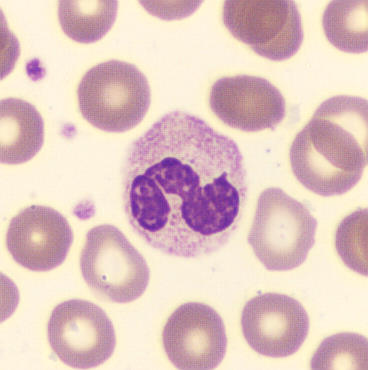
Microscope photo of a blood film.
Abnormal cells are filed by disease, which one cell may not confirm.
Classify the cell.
Neutrophil.